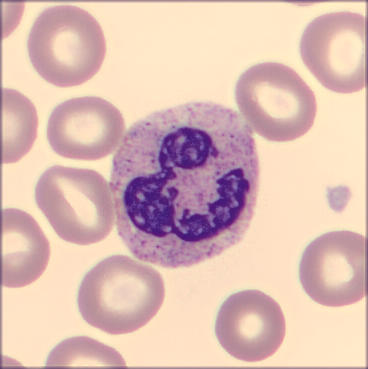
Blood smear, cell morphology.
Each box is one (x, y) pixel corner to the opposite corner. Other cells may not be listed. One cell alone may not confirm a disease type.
Neutrophil: (109, 100) to (261, 269)